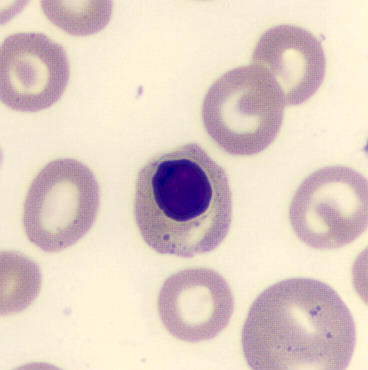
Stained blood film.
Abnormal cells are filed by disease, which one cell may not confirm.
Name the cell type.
The cell is an erythroblast.